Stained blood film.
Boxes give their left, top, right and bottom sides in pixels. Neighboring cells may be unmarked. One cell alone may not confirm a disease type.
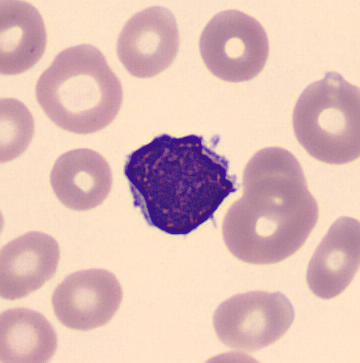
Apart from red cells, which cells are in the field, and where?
Lymphocyte: left=123, top=132, right=235, bottom=237